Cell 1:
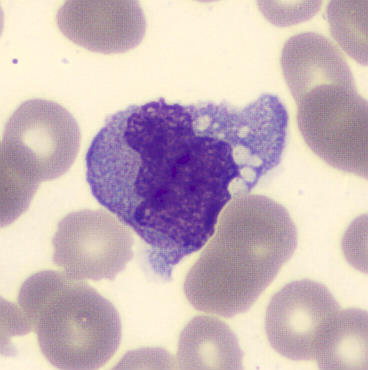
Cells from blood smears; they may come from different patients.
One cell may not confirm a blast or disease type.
Monocyte.
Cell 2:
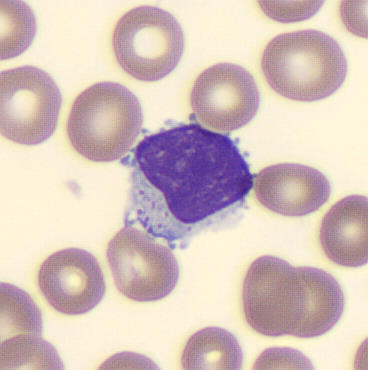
Large granular lymphocyte.